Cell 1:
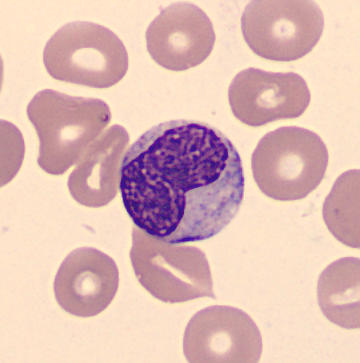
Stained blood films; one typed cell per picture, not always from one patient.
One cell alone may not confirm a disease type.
Metamyelocyte.
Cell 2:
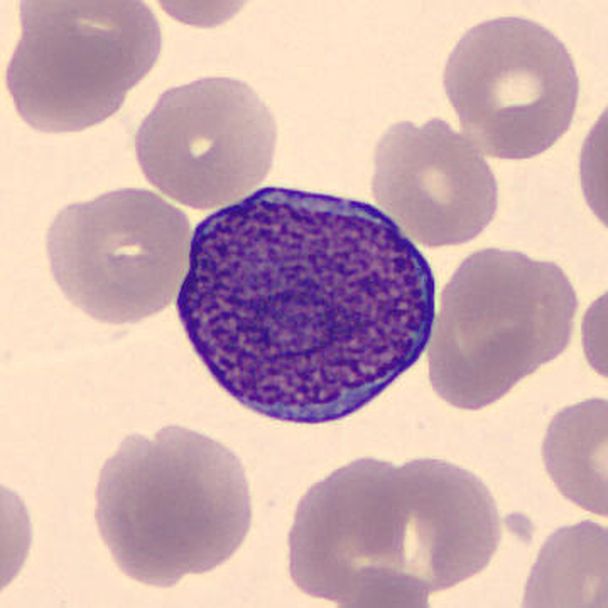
Myeloblast.
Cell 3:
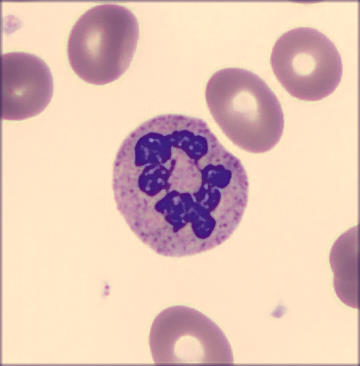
Neutrophil.
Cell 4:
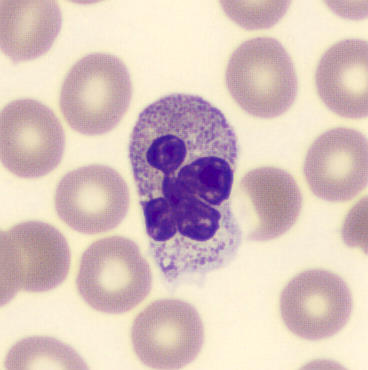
Neutrophil.
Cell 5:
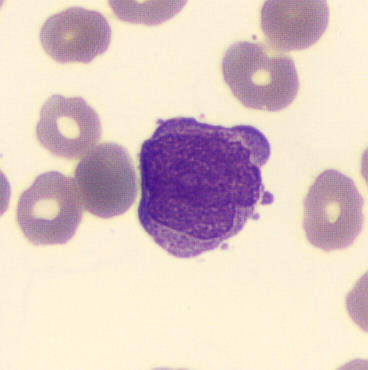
Acute promyelocytic leukemia (AML-M3) cell.
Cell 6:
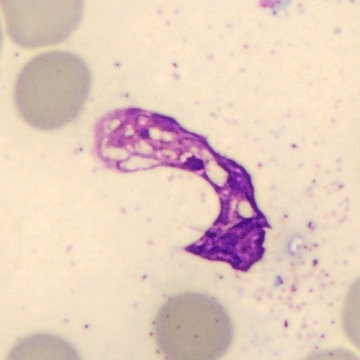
Lysed cell.